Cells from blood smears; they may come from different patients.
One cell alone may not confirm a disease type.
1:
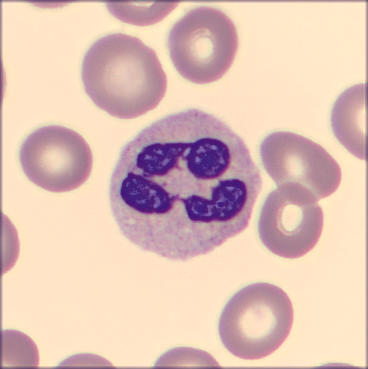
Neutrophil.
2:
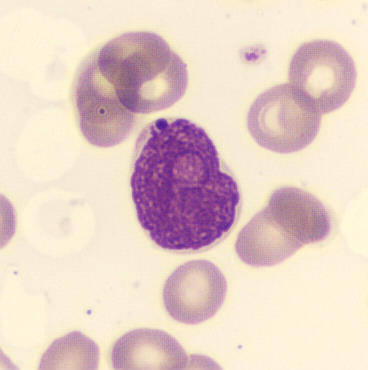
Lymphoblast.
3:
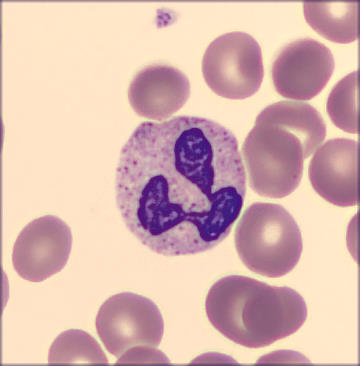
Neutrophil.